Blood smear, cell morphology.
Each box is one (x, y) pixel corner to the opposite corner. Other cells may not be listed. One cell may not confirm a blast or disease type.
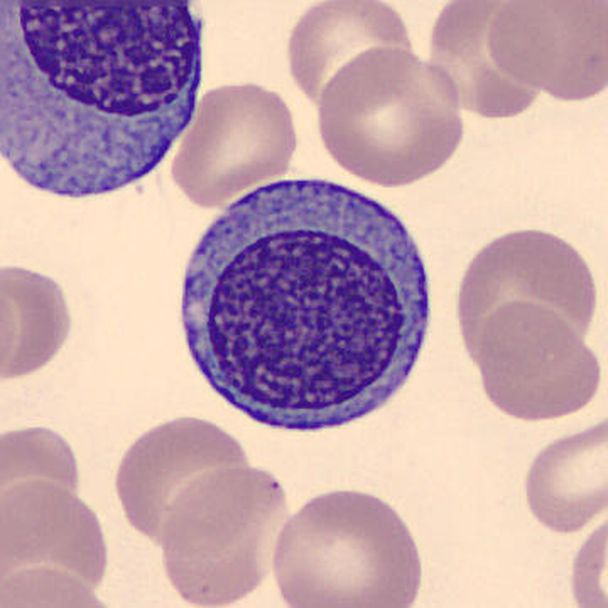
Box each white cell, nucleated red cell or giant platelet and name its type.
Monoblast: (2, 0) to (206, 172)
Monoblast: (159, 133) to (435, 425)